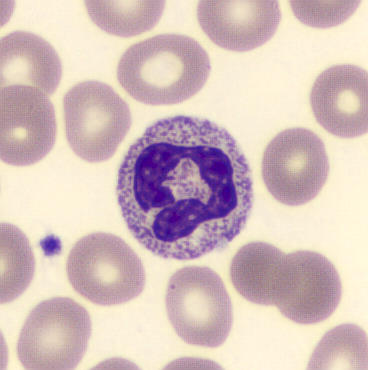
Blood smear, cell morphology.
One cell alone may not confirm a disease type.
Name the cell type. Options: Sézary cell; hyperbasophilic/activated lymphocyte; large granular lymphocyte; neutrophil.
Neutrophil.